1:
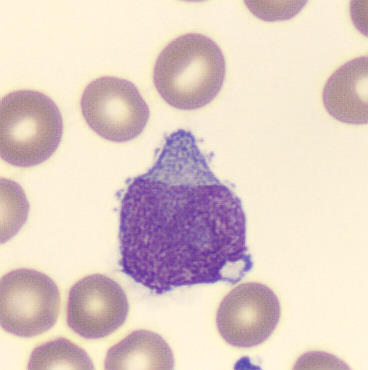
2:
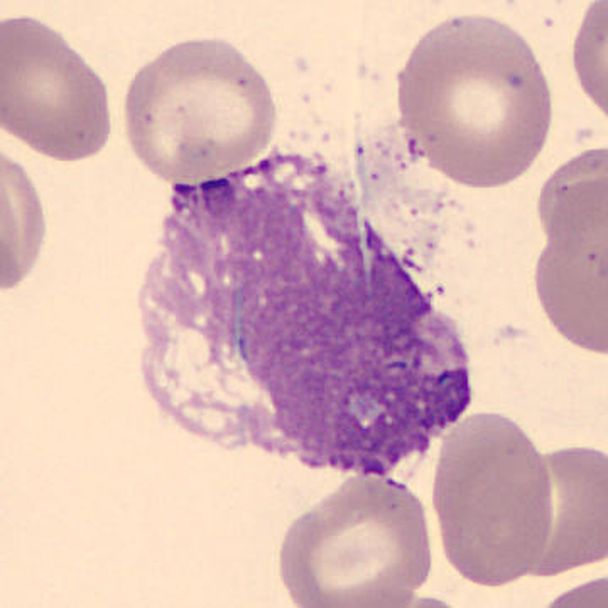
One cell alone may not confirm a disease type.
Cells from blood smears; they may come from different patients.
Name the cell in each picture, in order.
1: undifferentiated blast
2: lysed cell